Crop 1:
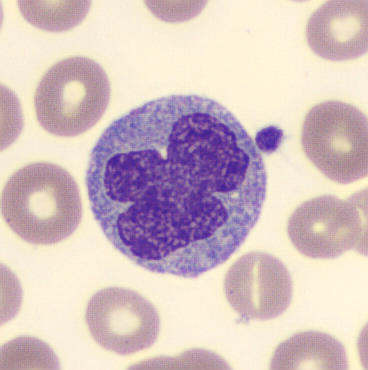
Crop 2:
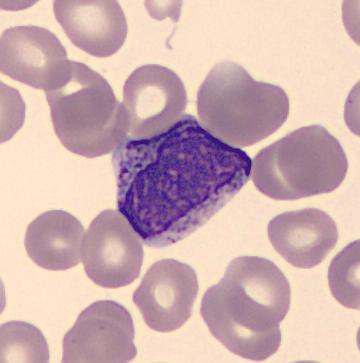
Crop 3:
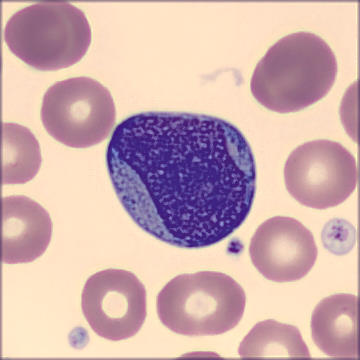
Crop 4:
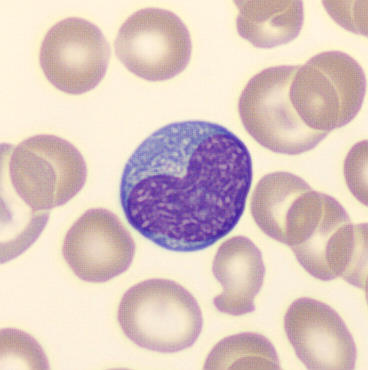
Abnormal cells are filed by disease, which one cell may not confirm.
Separate pictures from peripheral blood smears.
Crop 1: monocyte
Crop 2: myelocyte
Crop 3: myeloblast
Crop 4: hyperbasophilic/activated lymphocyte